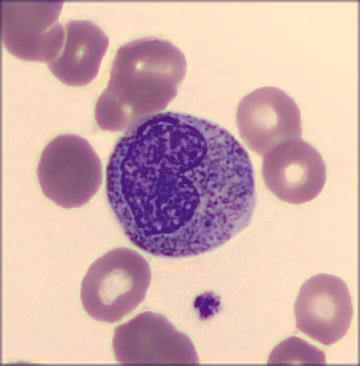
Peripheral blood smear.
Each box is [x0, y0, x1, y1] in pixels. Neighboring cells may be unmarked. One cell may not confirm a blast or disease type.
Metamyelocyte: [102, 110, 255, 260]